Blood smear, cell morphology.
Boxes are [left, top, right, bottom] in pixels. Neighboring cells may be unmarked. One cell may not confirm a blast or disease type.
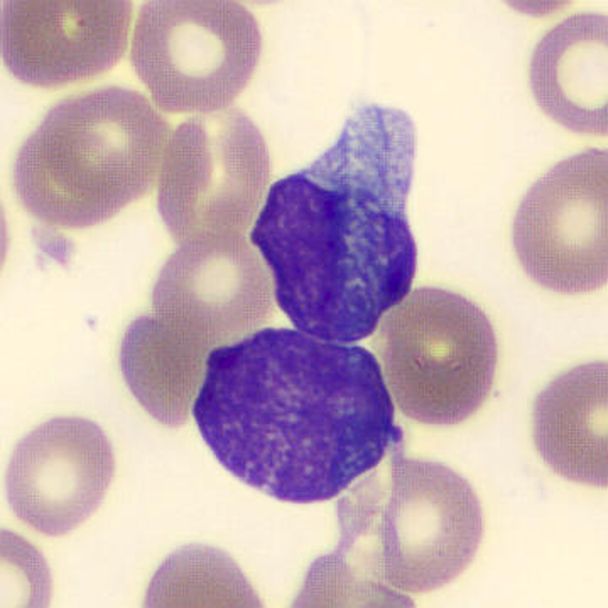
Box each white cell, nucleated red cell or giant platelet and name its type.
Undifferentiated blast: [192, 324, 397, 504]
Myeloblast: [250, 98, 428, 348]